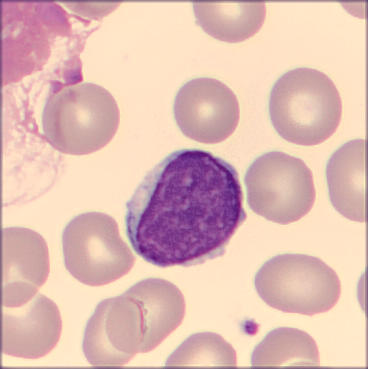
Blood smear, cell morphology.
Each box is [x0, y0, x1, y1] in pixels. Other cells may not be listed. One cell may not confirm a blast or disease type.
[123, 147, 245, 269]: lymphocyte